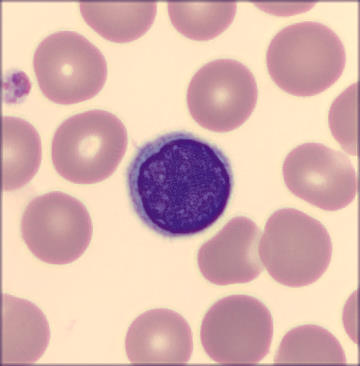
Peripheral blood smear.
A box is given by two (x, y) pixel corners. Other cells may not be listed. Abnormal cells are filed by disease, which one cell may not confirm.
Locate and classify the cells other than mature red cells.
Lymphocyte: (125, 130)-(234, 238)